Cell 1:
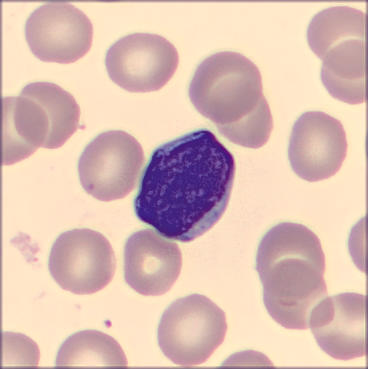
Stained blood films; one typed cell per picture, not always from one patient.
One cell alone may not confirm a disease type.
Chronic lymphocytic leukemia cell.
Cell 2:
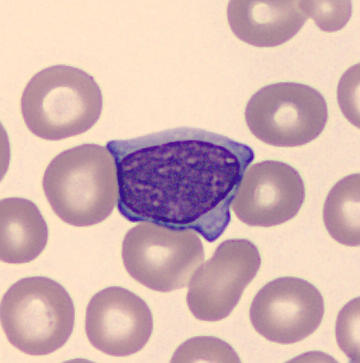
Hyperbasophilic/activated lymphocyte.
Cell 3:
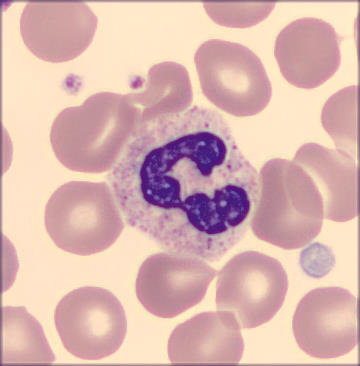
Neutrophil.